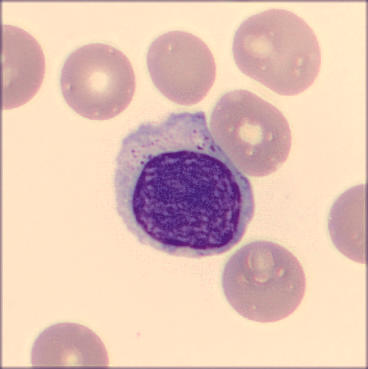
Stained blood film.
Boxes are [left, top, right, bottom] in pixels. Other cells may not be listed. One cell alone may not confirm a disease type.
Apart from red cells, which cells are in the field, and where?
Large granular lymphocyte: [111, 111, 252, 260]